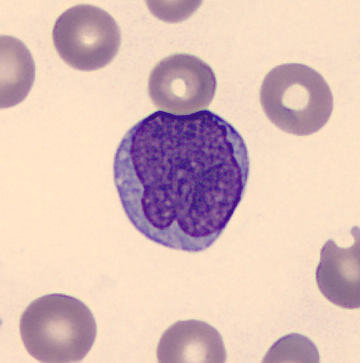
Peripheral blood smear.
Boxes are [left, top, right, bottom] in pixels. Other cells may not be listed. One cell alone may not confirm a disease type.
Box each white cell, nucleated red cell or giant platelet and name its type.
Lymphoblast: [111, 105, 251, 253]